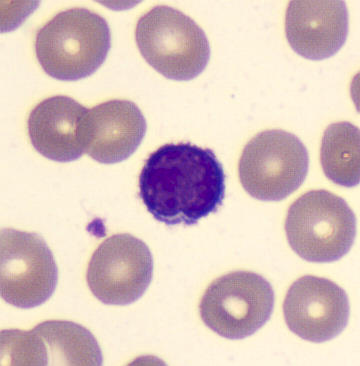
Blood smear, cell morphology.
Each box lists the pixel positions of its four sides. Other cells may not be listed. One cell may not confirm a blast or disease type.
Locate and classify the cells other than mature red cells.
Lymphocyte: left=134, top=138, right=228, bottom=228